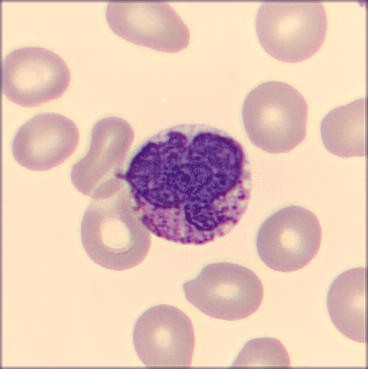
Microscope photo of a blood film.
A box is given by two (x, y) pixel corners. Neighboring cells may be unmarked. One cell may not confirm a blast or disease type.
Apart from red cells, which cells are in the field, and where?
Basophil: (124, 120)-(253, 248)